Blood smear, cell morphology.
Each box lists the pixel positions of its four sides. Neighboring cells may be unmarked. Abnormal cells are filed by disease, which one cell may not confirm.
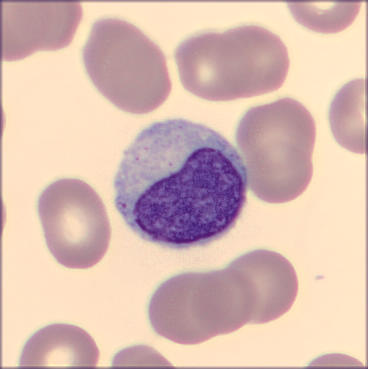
Large granular lymphocyte: left=111, top=117, right=248, bottom=251